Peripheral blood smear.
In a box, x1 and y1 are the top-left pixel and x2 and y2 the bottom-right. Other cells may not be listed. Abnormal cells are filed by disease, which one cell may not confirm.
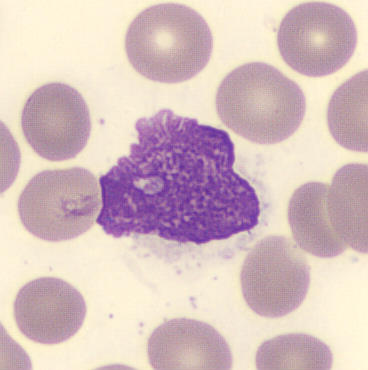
Lysed cell: x1=94 y1=106 x2=262 y2=278